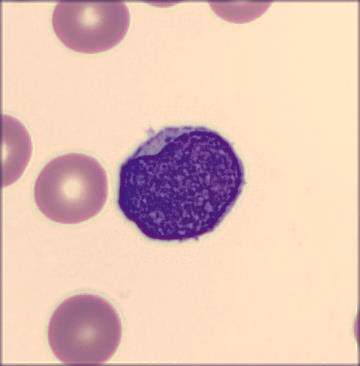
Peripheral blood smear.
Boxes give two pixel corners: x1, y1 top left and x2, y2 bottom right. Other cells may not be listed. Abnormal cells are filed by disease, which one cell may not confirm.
Lymphoblast: x1=115 y1=122 x2=246 y2=244